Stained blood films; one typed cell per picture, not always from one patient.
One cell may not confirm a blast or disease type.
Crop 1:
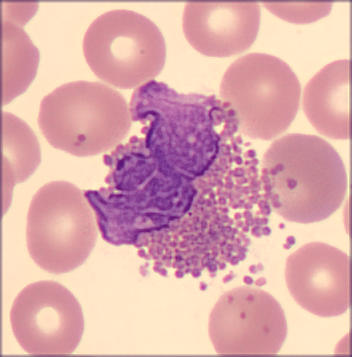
Eosinophil.
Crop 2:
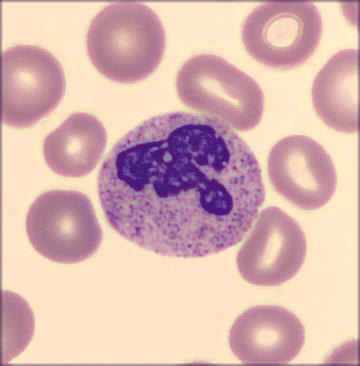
Neutrophil.